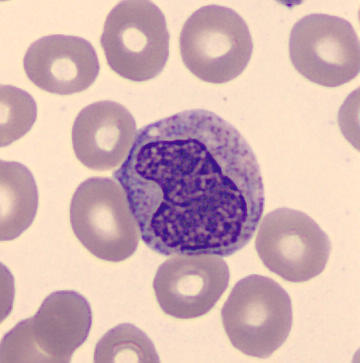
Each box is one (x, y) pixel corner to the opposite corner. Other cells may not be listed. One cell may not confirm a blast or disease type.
Peripheral blood smear.
Monocyte: (117, 106) to (268, 259)